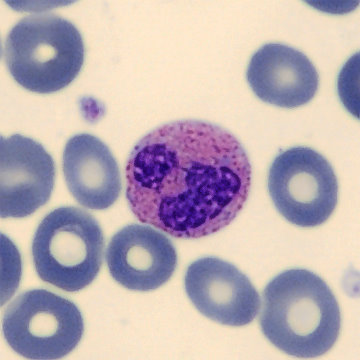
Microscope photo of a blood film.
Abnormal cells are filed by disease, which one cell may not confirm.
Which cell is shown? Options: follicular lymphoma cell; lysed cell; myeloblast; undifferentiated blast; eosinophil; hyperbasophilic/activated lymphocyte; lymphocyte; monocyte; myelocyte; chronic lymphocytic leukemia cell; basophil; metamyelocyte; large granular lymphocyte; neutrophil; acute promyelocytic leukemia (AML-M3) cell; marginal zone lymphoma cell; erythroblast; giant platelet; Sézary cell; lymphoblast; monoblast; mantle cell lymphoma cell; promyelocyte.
Neutrophil.